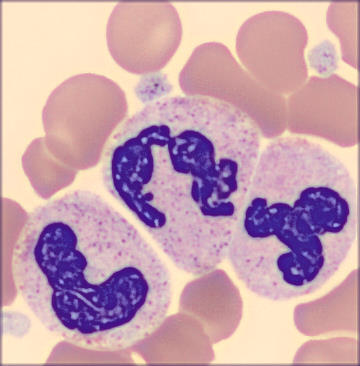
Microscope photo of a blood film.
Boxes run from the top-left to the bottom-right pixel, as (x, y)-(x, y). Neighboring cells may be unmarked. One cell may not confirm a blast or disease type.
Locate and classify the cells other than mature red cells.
Neutrophil: (12, 190)-(171, 349)
Neutrophil: (104, 96)-(257, 275)
Neutrophil: (229, 137)-(358, 302)
3 cells are marked: neutrophil (3).